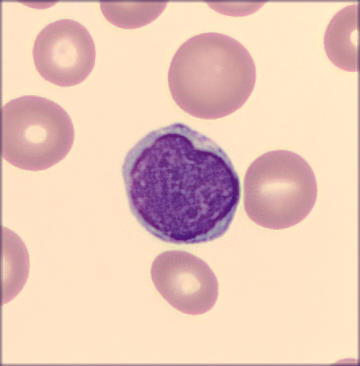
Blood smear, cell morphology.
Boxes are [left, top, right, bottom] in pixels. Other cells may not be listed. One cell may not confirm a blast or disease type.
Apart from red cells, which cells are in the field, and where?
Chronic lymphocytic leukemia cell: [121, 122, 240, 246]